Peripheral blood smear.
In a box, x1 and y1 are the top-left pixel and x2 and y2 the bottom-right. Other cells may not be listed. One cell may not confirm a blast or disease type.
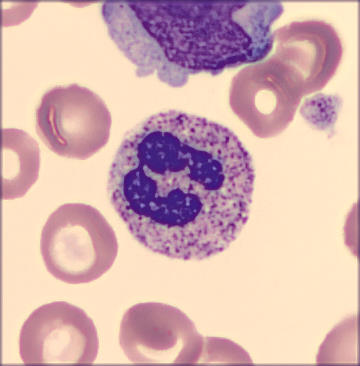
x1=99 y1=0 x2=258 y2=94: monocyte
x1=105 y1=108 x2=255 y2=263: neutrophil